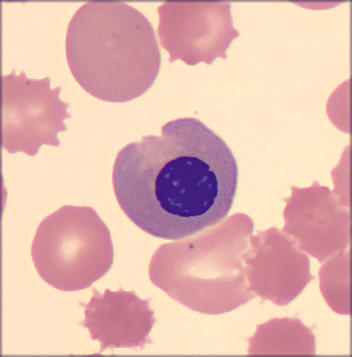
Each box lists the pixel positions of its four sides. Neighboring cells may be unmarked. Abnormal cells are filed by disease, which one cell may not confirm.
Stained blood film.
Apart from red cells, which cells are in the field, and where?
Erythroblast: left=113, top=116, right=241, bottom=243